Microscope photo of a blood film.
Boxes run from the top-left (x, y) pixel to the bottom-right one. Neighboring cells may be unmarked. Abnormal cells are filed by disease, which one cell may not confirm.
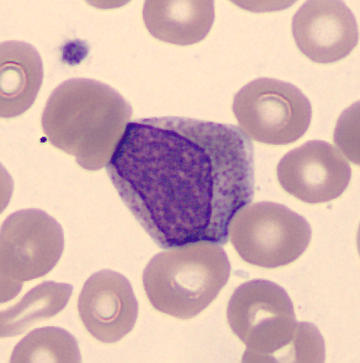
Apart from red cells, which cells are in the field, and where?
Myelocyte: (105, 111) to (252, 250)